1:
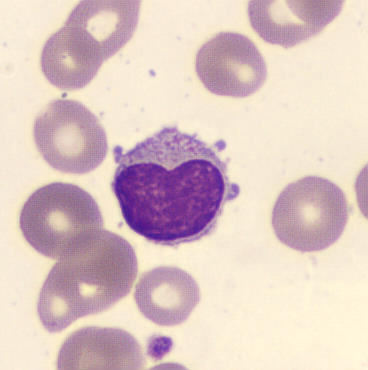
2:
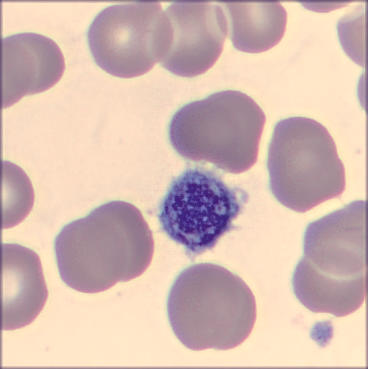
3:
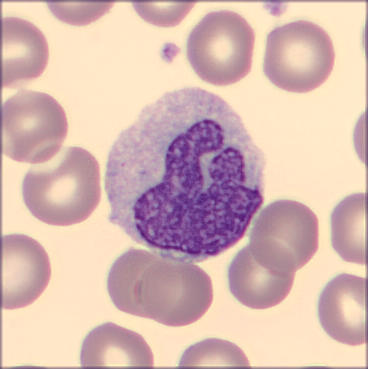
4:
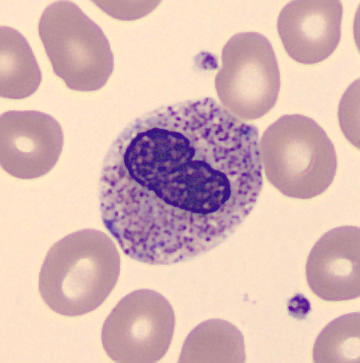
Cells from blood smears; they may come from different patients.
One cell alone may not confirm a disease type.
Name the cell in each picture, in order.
1: large granular lymphocyte
2: giant platelet
3: monocyte
4: metamyelocyte